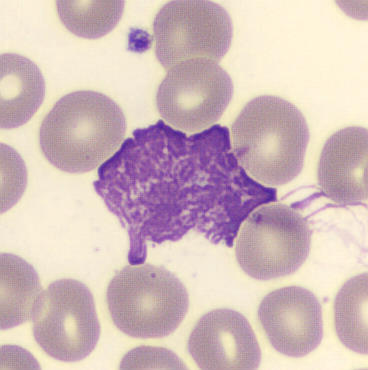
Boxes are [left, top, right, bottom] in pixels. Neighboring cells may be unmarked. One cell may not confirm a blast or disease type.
Blood smear, cell morphology.
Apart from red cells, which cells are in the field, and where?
Lysed cell: [92, 117, 270, 262]